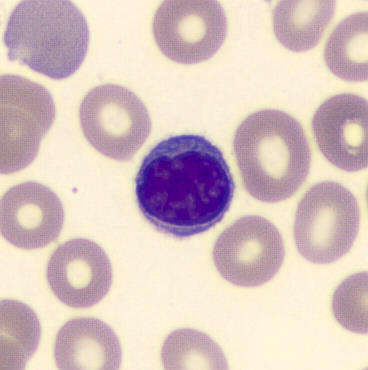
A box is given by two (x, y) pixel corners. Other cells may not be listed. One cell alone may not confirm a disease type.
Blood smear, cell morphology.
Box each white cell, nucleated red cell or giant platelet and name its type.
Lymphocyte: (133, 131)-(235, 240)